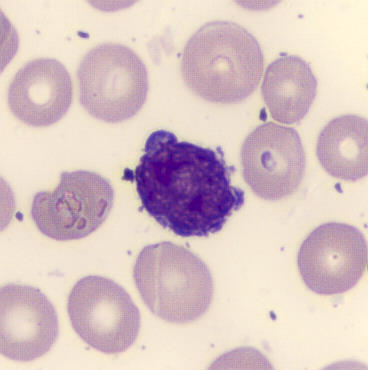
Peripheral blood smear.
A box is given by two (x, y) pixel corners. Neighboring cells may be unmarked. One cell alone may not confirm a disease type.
Lymphoblast: (133, 128)-(243, 239)